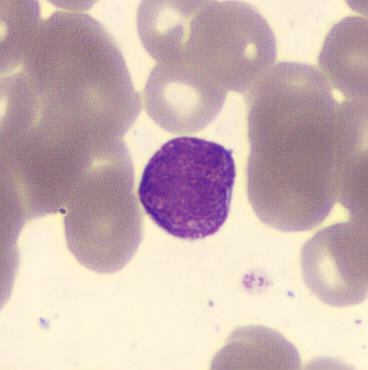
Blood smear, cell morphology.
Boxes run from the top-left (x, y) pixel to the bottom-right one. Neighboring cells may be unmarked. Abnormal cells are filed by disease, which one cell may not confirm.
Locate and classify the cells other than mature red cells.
Sézary cell: (137, 135) to (238, 241)